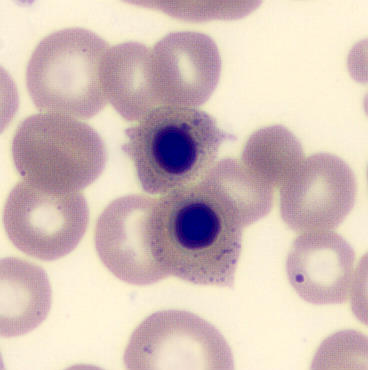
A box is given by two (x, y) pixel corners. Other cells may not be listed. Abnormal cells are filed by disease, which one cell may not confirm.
Microscope photo of a blood film.
Erythroblast: (126, 105)-(221, 193)
Erythroblast: (146, 183)-(243, 287)